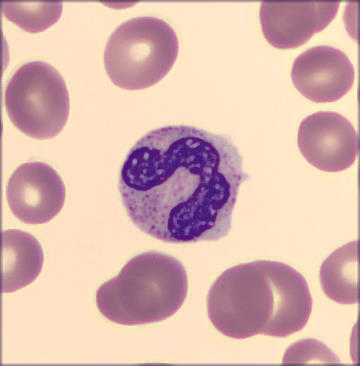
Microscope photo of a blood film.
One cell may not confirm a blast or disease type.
Neutrophil.